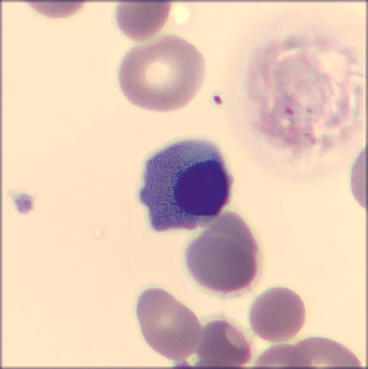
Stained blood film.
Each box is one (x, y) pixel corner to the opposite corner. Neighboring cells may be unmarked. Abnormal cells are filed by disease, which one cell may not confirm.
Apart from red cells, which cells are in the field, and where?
Erythroblast: (138, 137) to (232, 233)